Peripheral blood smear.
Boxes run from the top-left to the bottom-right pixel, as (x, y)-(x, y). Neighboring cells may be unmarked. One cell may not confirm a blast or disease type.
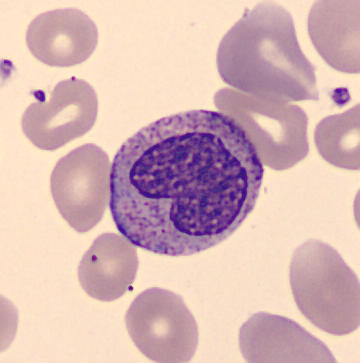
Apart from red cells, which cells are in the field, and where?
Metamyelocyte: (107, 107)-(265, 258)